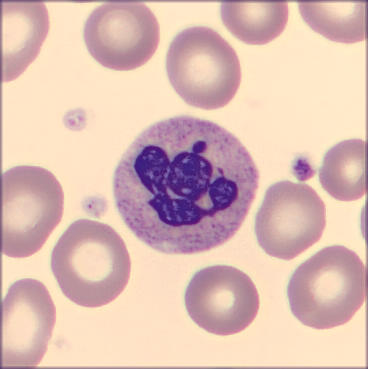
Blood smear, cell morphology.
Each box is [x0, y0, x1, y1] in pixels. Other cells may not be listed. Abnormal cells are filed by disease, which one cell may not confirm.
Neutrophil: [112, 114, 259, 258]